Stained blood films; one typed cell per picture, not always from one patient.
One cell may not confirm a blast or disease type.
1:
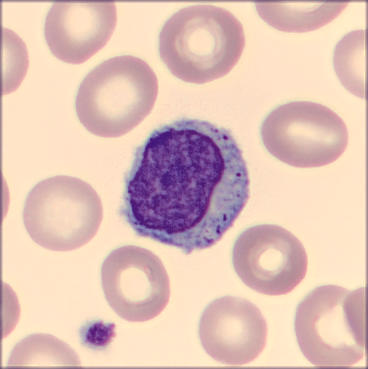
Large granular lymphocyte.
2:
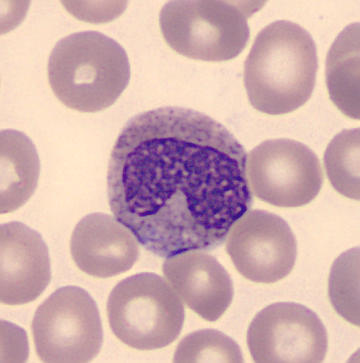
Metamyelocyte.